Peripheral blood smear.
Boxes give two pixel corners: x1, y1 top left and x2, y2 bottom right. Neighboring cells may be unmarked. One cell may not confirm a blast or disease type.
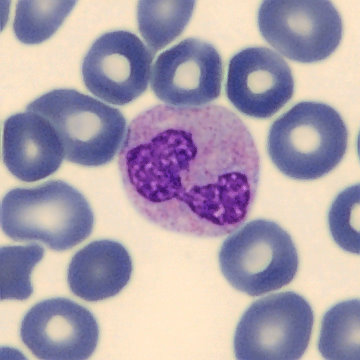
x1=116 y1=101 x2=263 y2=240: neutrophil